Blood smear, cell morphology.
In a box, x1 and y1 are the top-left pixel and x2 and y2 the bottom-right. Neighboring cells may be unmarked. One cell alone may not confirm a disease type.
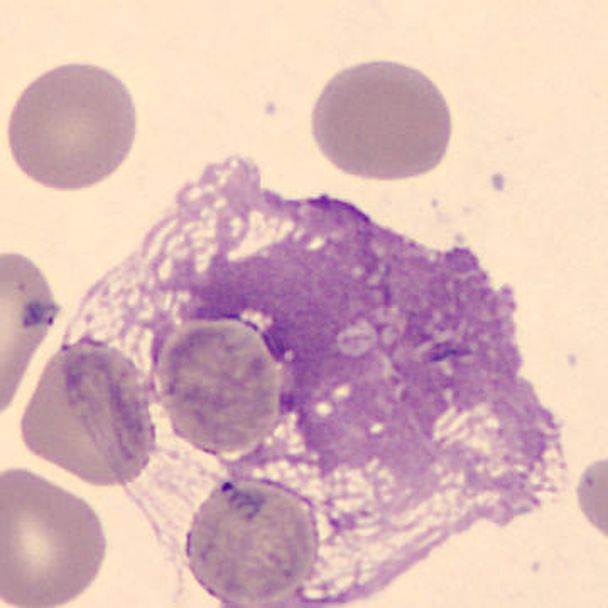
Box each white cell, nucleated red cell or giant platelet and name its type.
Lysed cell: x1=36 y1=162 x2=545 y2=603